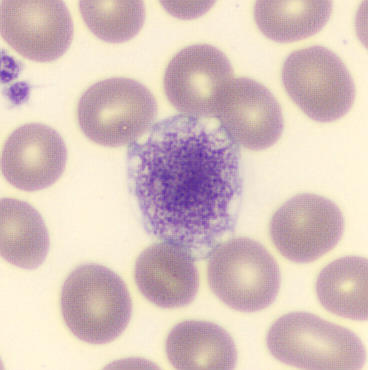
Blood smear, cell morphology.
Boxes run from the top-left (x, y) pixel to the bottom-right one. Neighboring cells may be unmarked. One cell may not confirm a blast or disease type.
Giant platelet: (125, 108) to (245, 255)